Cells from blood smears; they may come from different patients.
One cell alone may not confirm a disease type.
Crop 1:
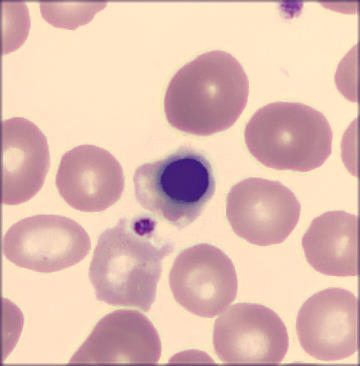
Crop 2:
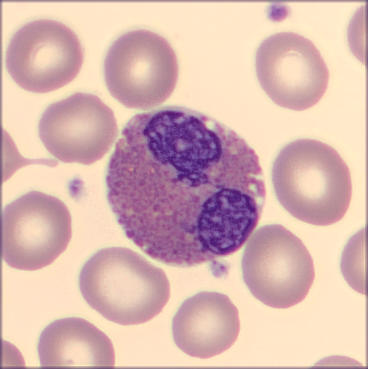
Crop 1: erythroblast
Crop 2: eosinophil